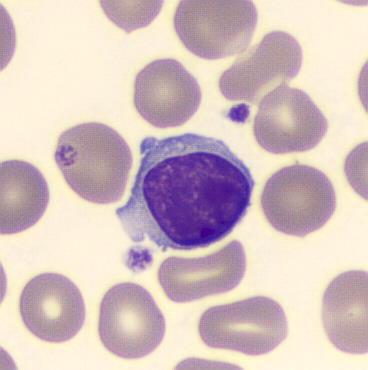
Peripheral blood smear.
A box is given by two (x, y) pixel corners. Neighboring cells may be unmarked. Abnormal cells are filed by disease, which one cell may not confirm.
Lymphocyte: (117, 129)-(256, 253)